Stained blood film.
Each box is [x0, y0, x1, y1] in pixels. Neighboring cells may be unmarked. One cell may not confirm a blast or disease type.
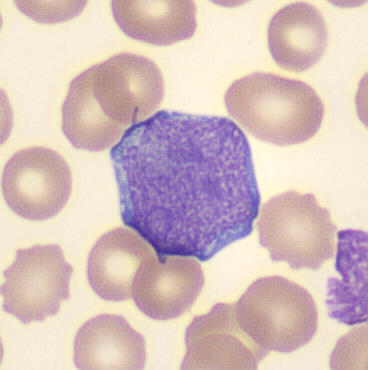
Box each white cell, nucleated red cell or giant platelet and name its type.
Undifferentiated blast: [108, 104, 264, 262]
Undifferentiated blast: [322, 225, 368, 329]